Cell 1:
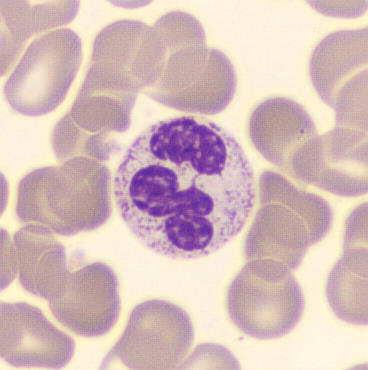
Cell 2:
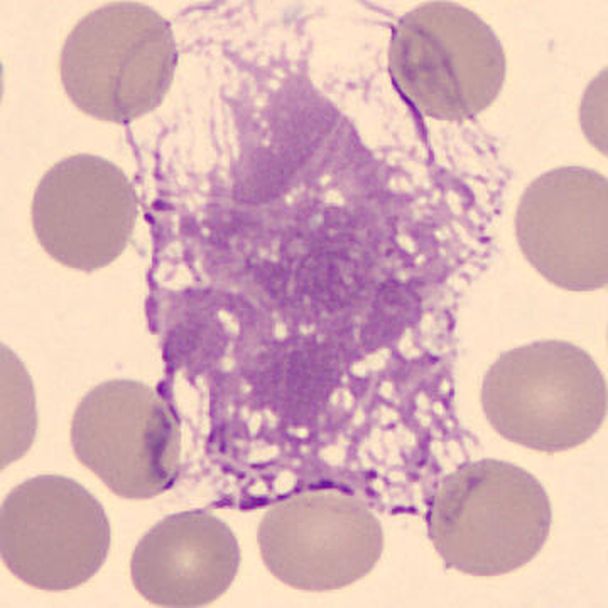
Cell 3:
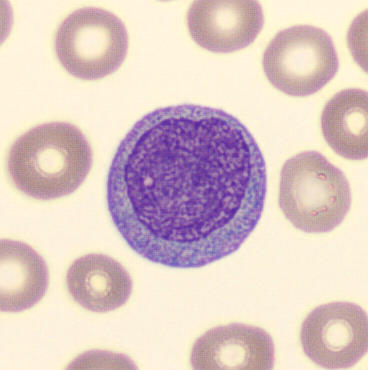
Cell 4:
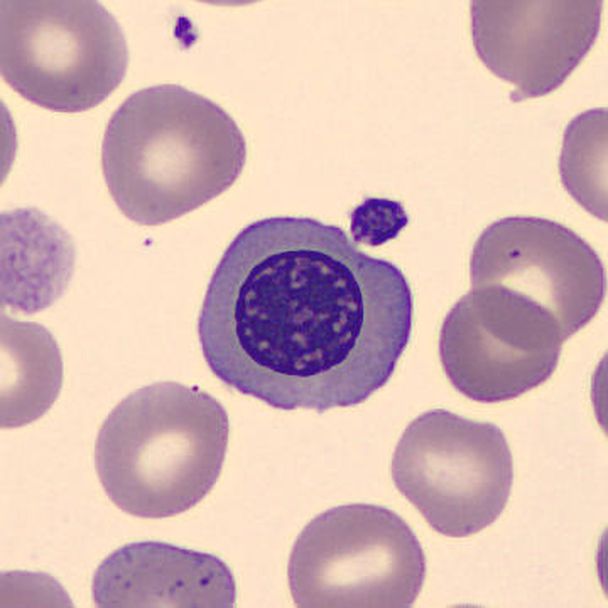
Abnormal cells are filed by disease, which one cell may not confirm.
Stained blood films; one typed cell per picture, not always from one patient.
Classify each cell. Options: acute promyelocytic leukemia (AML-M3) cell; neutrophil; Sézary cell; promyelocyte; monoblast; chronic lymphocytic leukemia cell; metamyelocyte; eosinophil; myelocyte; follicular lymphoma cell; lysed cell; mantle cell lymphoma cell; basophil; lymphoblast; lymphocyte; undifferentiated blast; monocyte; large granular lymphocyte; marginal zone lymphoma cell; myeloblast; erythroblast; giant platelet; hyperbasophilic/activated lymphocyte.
Cell 1: neutrophil
Cell 2: lysed cell
Cell 3: monoblast
Cell 4: erythroblast